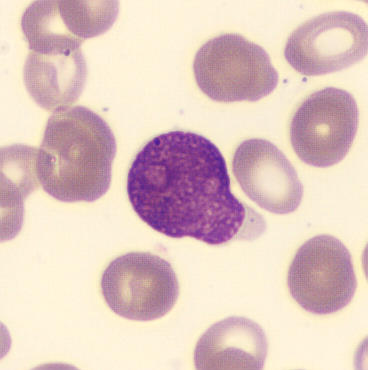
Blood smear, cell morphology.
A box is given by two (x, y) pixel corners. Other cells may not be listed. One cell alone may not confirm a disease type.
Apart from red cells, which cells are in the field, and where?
Lymphoblast: (123, 126)-(253, 246)